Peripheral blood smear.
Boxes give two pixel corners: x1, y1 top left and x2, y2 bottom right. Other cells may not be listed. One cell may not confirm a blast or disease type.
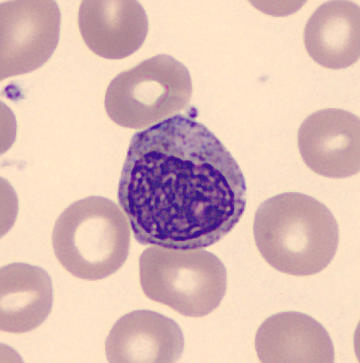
Myelocyte: x1=116 y1=112 x2=249 y2=253